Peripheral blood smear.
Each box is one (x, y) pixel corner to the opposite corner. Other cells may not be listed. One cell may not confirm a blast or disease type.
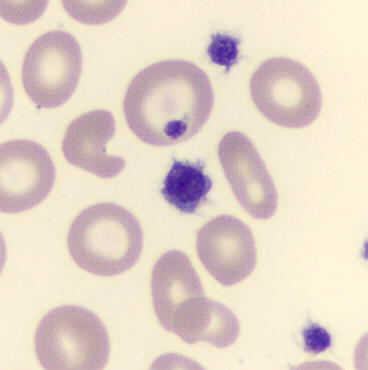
Giant platelet: (146, 149) to (207, 214)